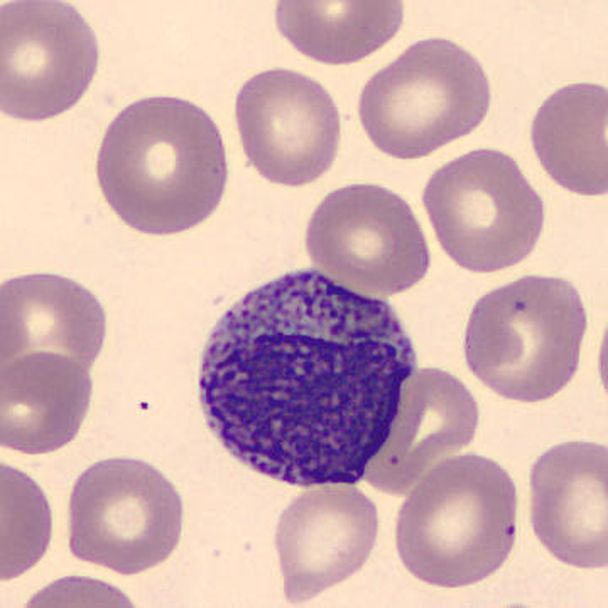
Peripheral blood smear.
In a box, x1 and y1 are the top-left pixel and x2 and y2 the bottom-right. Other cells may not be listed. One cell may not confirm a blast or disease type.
Myelocyte: x1=196 y1=266 x2=419 y2=490